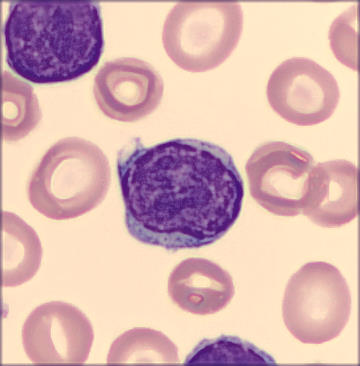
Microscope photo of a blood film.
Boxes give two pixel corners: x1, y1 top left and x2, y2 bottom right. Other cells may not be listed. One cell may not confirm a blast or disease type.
Chronic lymphocytic leukemia cell: x1=3 y1=0 x2=108 y2=86
Chronic lymphocytic leukemia cell: x1=116 y1=134 x2=244 y2=253